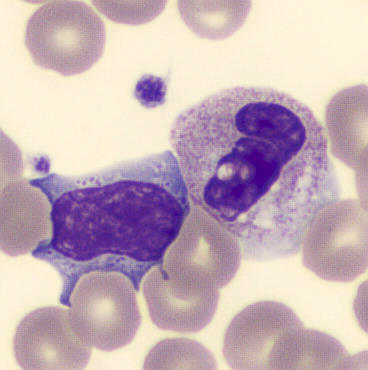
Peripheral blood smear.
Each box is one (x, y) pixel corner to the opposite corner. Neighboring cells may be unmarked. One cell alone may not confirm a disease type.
Hyperbasophilic/activated lymphocyte: (42, 154) to (185, 289)
Neutrophil: (183, 77) to (345, 236)